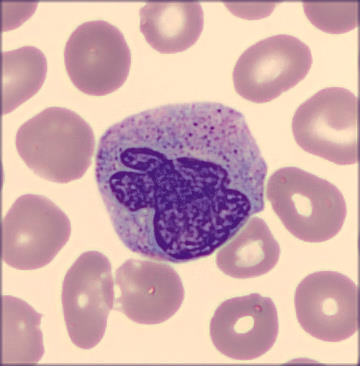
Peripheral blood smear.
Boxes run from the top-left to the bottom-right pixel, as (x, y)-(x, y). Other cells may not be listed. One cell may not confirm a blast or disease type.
Monocyte: (93, 98)-(268, 265)